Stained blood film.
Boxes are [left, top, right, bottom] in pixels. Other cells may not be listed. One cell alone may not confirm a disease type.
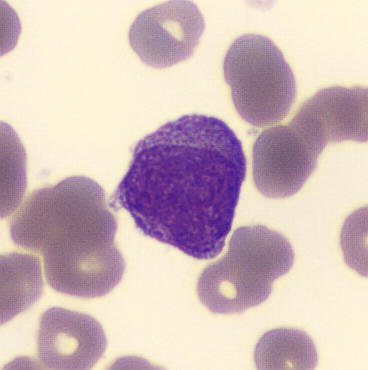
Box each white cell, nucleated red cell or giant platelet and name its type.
Acute promyelocytic leukemia (AML-M3) cell: [114, 111, 248, 260]